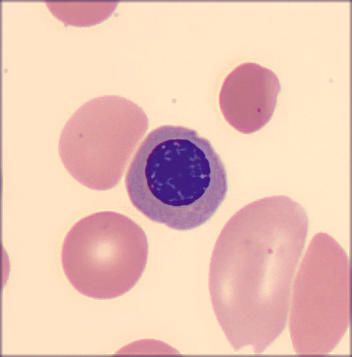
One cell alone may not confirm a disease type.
Blood smear, cell morphology.
Erythroblast.